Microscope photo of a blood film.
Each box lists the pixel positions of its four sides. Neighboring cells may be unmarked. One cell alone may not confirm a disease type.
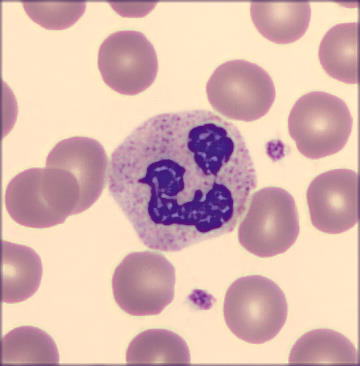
left=108, top=105, right=256, bottom=252: neutrophil